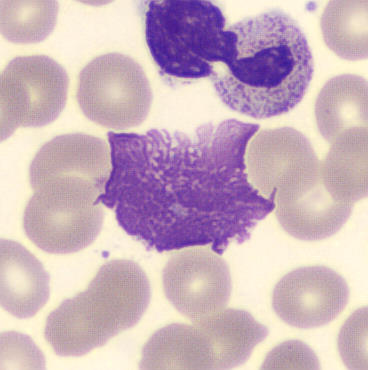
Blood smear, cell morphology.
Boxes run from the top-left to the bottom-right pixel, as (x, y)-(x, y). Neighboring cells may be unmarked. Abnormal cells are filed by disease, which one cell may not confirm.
(99, 124)-(269, 256): lysed cell